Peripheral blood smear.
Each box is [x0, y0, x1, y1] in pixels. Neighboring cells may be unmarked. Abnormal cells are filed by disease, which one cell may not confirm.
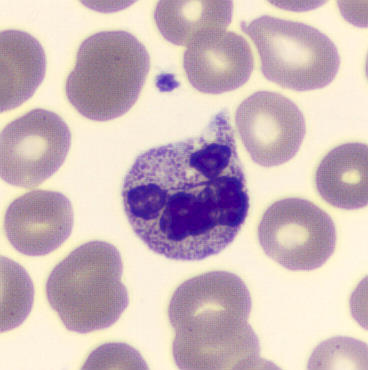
[119, 117, 254, 266]: neutrophil